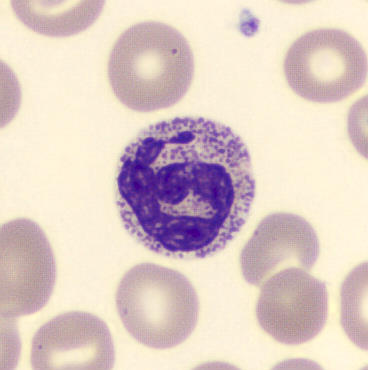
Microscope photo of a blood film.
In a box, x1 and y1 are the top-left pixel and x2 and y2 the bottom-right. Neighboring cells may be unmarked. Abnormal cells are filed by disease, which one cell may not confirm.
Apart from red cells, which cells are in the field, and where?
Neutrophil: x1=112 y1=114 x2=258 y2=263